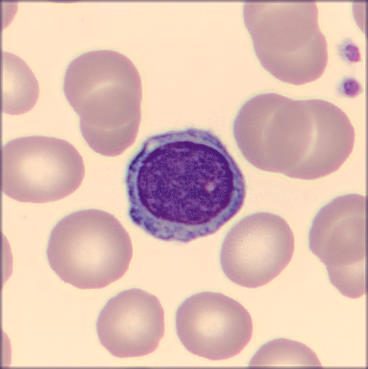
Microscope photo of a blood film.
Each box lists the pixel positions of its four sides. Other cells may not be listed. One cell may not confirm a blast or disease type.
left=123, top=125, right=246, bottom=244: lymphocyte